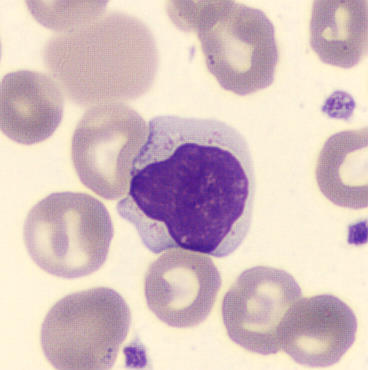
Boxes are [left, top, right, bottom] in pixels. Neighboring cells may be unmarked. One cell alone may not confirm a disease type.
Stained blood film.
[117, 115, 258, 260]: large granular lymphocyte